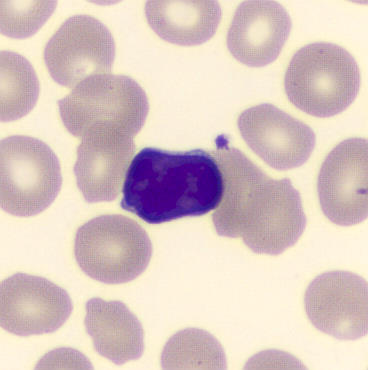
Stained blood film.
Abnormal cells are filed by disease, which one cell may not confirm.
Classified as a chronic lymphocytic leukemia cell.